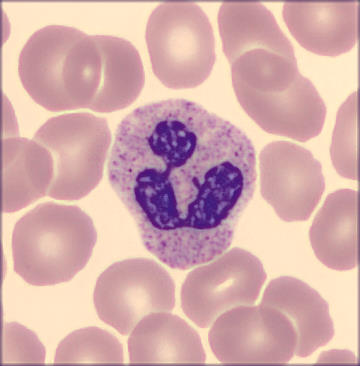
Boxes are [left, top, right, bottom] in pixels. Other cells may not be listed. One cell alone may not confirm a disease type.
Microscope photo of a blood film.
[106, 98, 257, 271]: neutrophil